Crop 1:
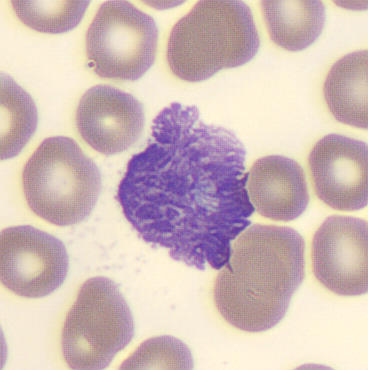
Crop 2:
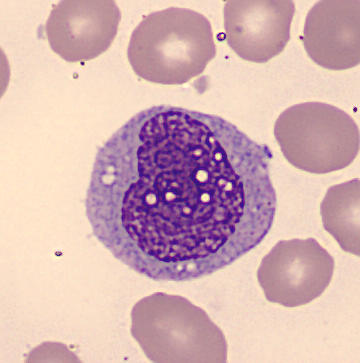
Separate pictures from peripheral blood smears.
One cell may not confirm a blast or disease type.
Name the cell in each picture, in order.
Crop 1: lysed cell
Crop 2: monoblast